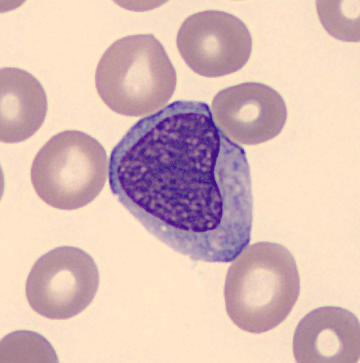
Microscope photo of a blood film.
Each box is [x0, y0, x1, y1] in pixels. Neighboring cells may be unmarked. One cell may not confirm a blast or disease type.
Hyperbasophilic/activated lymphocyte: [106, 97, 250, 264]